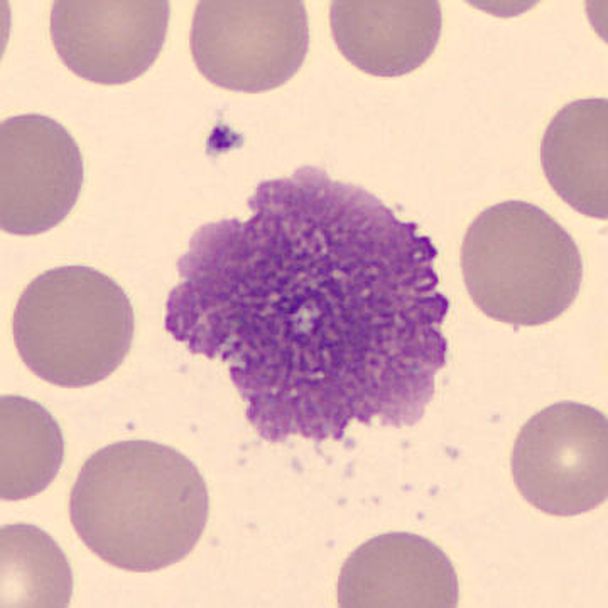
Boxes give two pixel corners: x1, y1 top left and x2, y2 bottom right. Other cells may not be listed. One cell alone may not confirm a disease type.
Blood smear, cell morphology.
x1=161 y1=168 x2=452 y2=447: lysed cell